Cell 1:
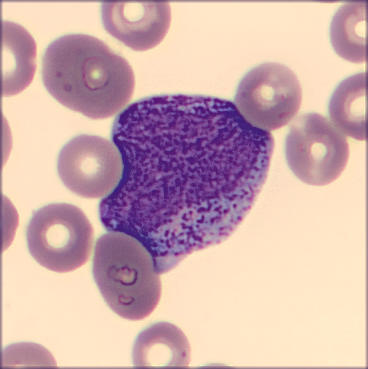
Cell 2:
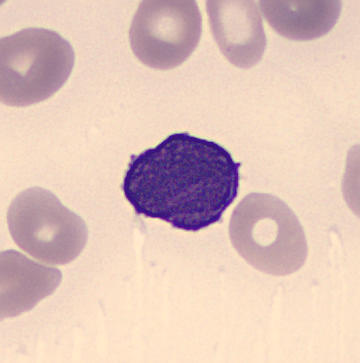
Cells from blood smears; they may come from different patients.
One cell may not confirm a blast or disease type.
Cell 1: promyelocyte
Cell 2: acute promyelocytic leukemia (AML-M3) cell